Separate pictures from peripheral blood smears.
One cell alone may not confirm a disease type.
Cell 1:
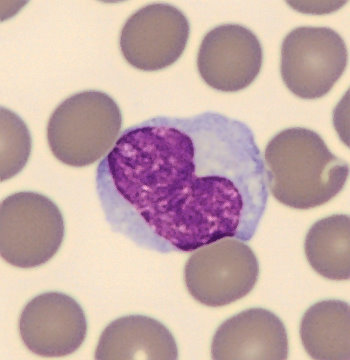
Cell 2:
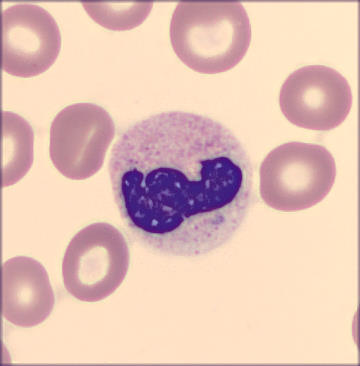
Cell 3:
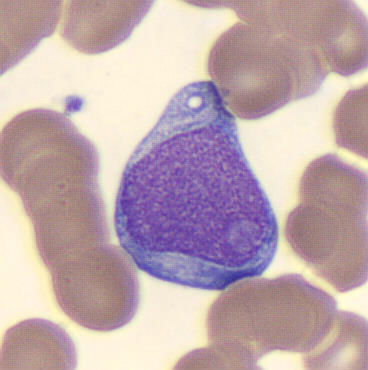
Cell 1: follicular lymphoma cell
Cell 2: neutrophil
Cell 3: monoblast